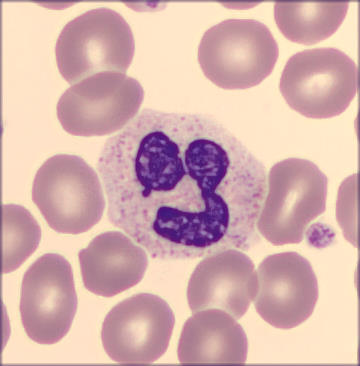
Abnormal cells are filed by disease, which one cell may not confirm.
Blood smear, cell morphology.
Cell type: neutrophil.